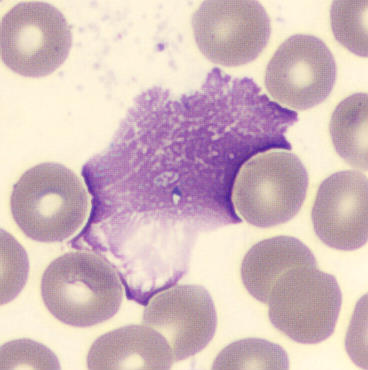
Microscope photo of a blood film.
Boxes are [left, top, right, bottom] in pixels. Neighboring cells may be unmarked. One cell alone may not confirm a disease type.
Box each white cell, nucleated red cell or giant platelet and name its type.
Lysed cell: [82, 66, 294, 280]